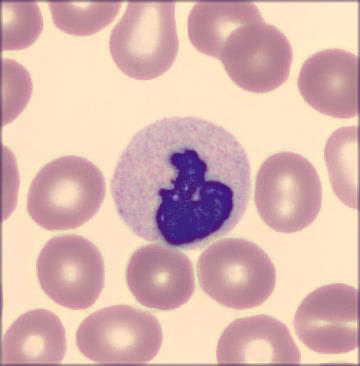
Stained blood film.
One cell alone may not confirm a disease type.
Cell type: neutrophil.